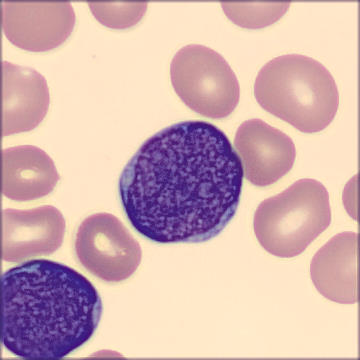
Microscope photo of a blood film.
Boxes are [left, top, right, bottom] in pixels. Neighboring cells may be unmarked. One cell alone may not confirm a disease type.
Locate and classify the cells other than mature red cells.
Undifferentiated blast: [1, 257, 103, 360]
Undifferentiated blast: [117, 118, 246, 246]